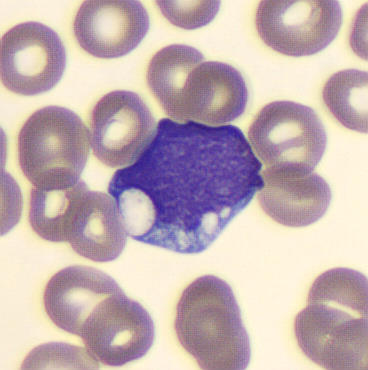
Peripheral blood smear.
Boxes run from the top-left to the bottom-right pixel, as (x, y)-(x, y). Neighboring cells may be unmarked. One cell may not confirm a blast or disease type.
Myeloblast: (106, 109)-(266, 257)